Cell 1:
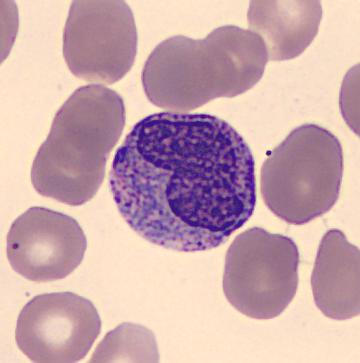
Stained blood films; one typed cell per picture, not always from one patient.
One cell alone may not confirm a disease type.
Metamyelocyte.
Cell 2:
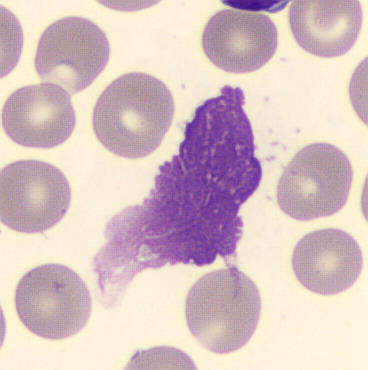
Lysed cell.
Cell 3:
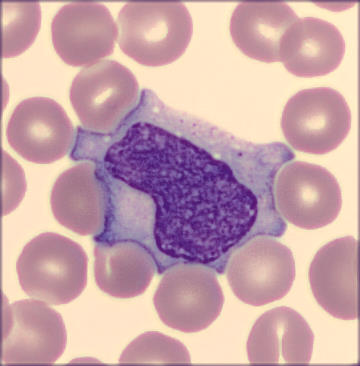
Monocyte.